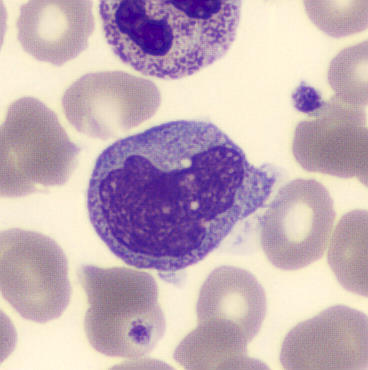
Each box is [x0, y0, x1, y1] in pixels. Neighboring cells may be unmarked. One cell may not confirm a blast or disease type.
Stained blood film.
[84, 117, 273, 273]: monocyte